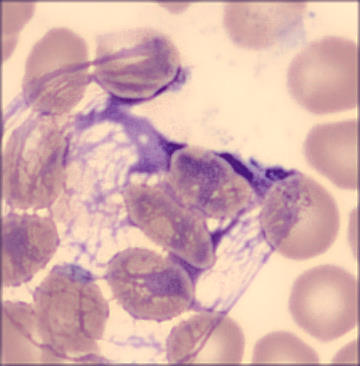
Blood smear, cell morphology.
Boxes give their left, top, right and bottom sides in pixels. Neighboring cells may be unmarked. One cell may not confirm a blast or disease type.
left=8, top=103, right=306, bottom=325: lysed cell